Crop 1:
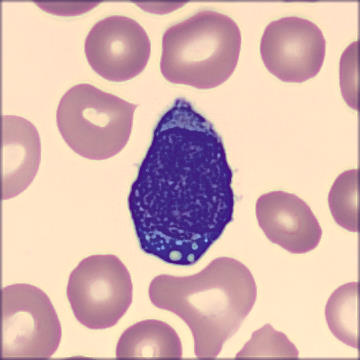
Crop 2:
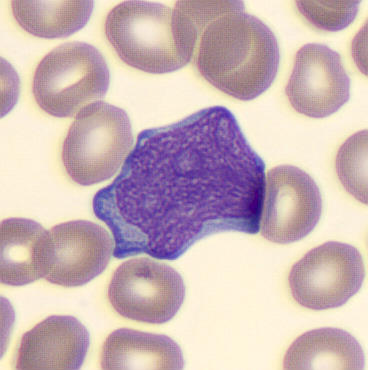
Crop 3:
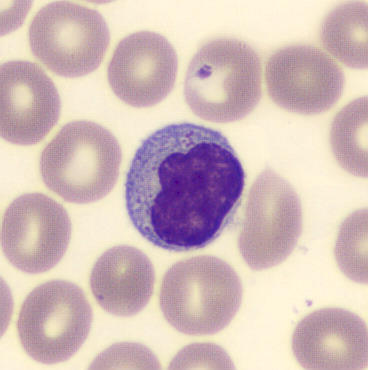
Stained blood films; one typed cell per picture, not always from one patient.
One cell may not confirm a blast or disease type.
Crop 1: lymphoblast
Crop 2: myeloblast
Crop 3: large granular lymphocyte